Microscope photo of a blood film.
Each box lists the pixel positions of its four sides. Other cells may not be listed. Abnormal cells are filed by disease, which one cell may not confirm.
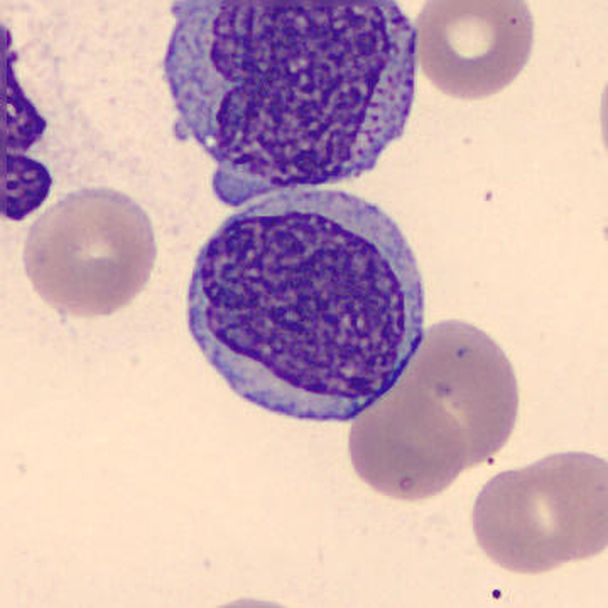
Monoblast: left=159, top=0, right=421, bottom=207
Monoblast: left=185, top=188, right=428, bottom=426